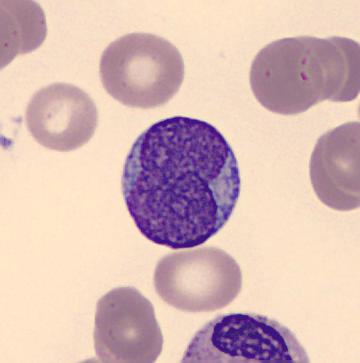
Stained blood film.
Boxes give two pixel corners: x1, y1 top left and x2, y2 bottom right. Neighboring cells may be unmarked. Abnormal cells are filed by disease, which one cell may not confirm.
Myeloblast: x1=118 y1=115 x2=243 y2=250